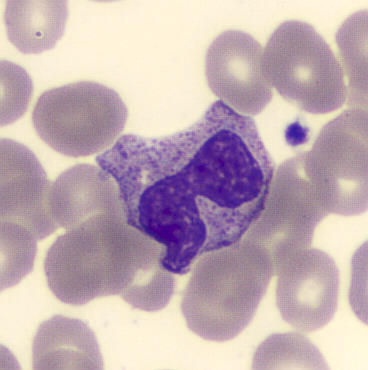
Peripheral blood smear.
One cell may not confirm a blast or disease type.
Metamyelocyte.